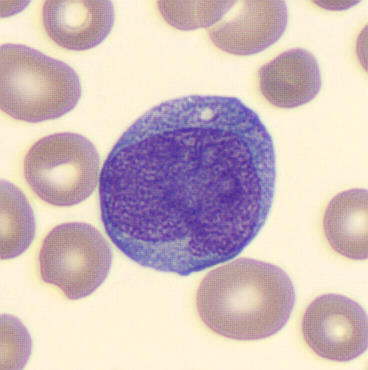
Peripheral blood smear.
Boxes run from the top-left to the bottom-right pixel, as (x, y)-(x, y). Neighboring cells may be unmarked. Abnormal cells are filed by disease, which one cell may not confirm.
Monoblast: (96, 87)-(281, 280)